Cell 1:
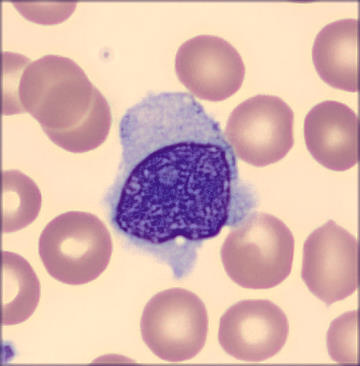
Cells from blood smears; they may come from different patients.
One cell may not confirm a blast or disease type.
Marginal zone lymphoma cell.
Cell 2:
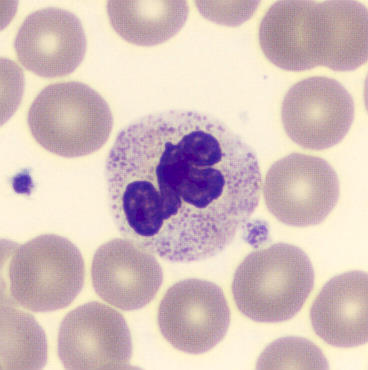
Neutrophil.